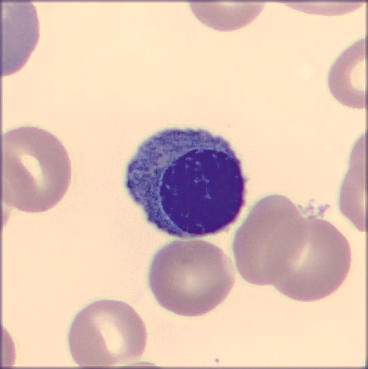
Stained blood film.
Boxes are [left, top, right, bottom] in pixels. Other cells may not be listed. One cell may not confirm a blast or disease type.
Erythroblast: [123, 123, 247, 238]